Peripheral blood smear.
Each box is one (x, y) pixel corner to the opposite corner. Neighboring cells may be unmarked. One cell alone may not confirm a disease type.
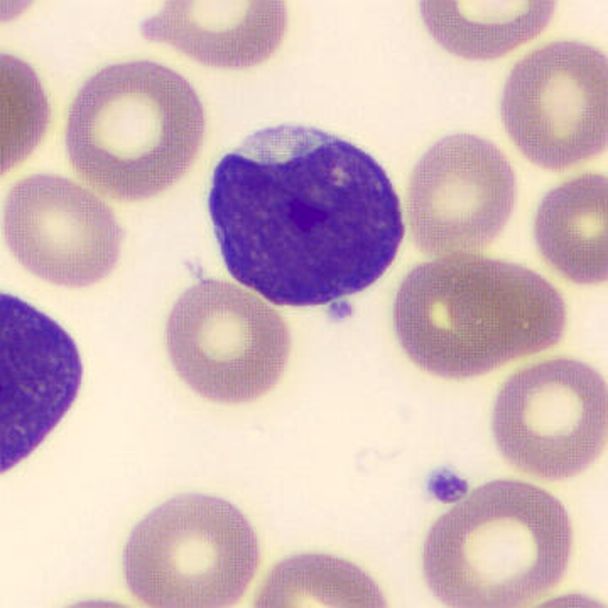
(206, 116) to (405, 307): undifferentiated blast